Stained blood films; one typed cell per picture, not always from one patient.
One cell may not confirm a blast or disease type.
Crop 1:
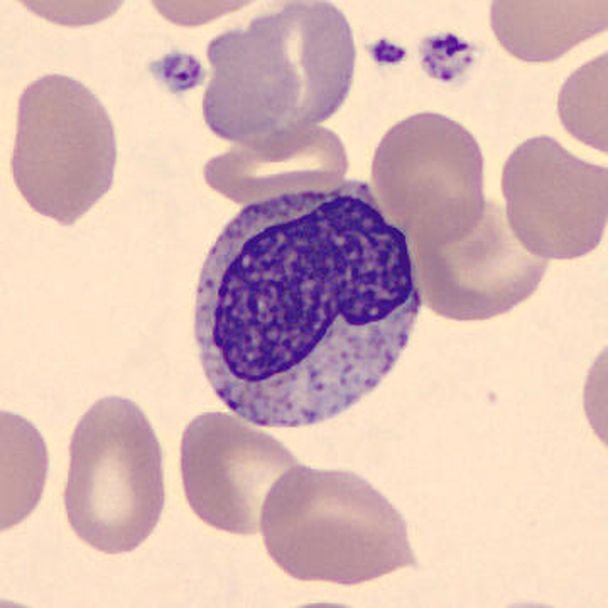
Metamyelocyte.
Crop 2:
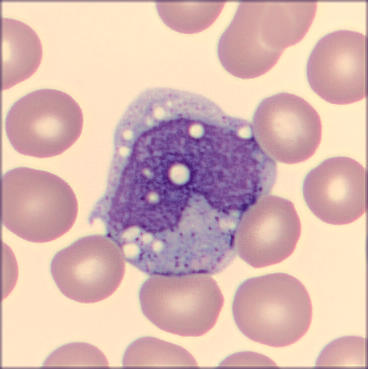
Monocyte.
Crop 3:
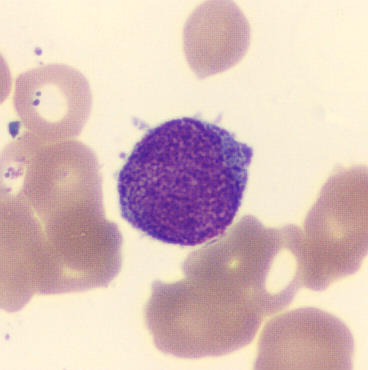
Acute promyelocytic leukemia (AML-M3) cell.